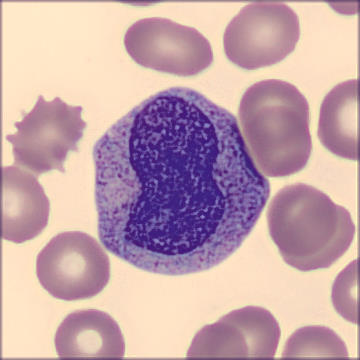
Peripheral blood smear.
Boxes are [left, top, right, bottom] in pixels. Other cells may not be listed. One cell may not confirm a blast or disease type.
Acute promyelocytic leukemia (AML-M3) cell: [92, 85, 265, 279]